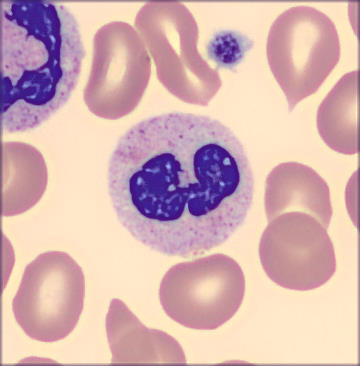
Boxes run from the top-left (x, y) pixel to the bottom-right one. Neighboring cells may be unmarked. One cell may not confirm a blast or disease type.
Blood smear, cell morphology.
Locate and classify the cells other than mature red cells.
Neutrophil: (0, 0) to (83, 136)
Neutrophil: (105, 111) to (255, 259)